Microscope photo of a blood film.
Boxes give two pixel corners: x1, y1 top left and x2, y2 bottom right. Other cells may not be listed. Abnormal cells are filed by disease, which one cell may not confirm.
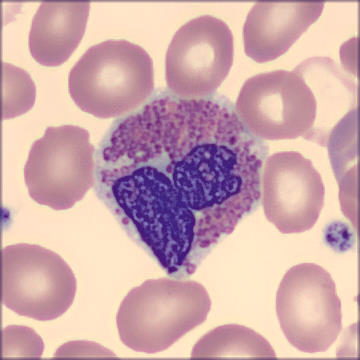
Eosinophil: x1=90 y1=90 x2=267 y2=277